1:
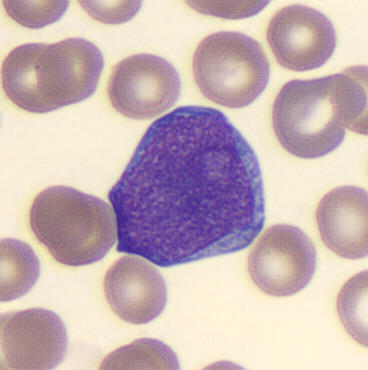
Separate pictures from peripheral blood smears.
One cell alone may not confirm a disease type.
Myeloblast.
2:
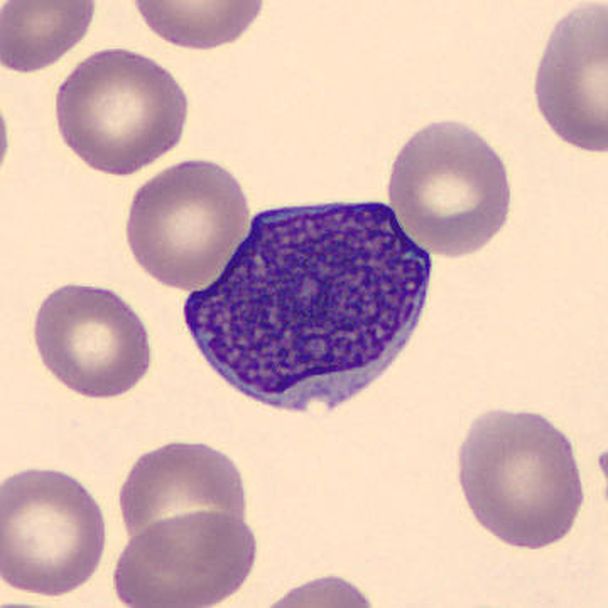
Myeloblast.
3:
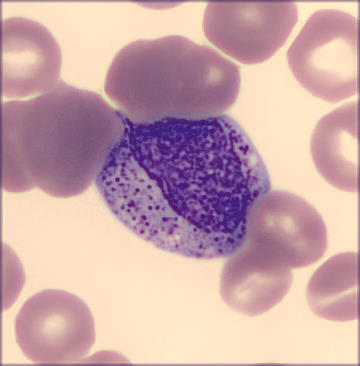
Myelocyte.
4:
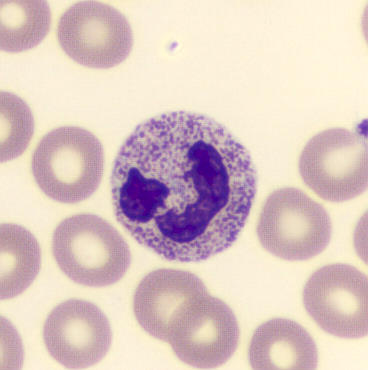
Neutrophil.
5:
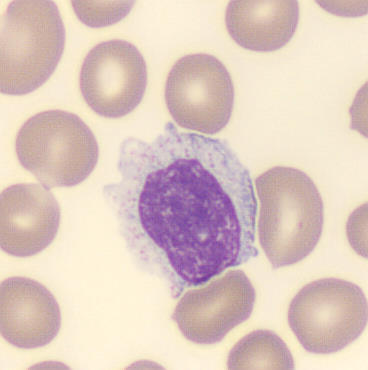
Large granular lymphocyte.
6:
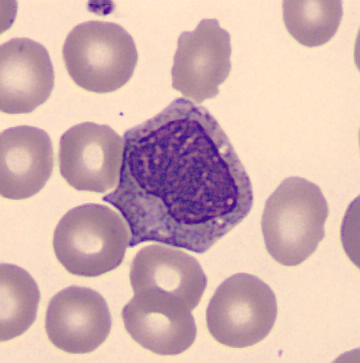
Metamyelocyte.